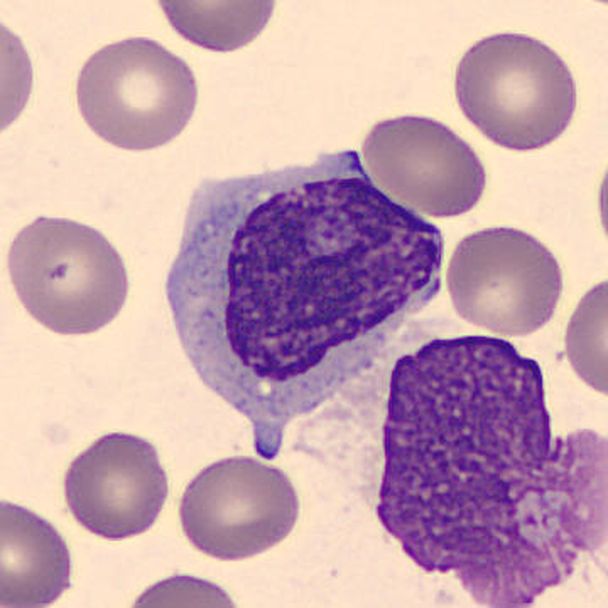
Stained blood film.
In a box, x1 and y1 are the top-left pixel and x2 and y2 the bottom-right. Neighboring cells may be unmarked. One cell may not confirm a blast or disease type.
Marginal zone lymphoma cell: x1=163 y1=148 x2=440 y2=443
Lysed cell: x1=377 y1=356 x2=573 y2=608